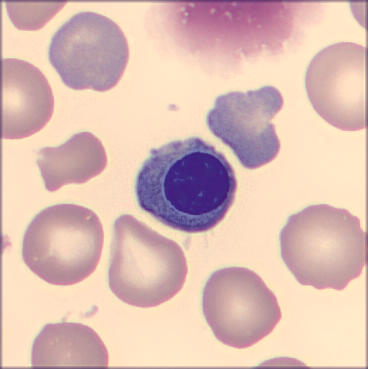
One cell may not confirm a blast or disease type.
Stained blood film.
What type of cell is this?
Erythroblast.